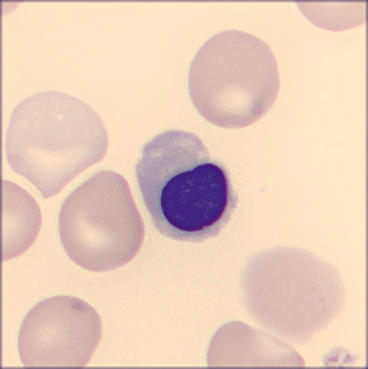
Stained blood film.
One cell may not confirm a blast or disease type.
This is an erythroblast.